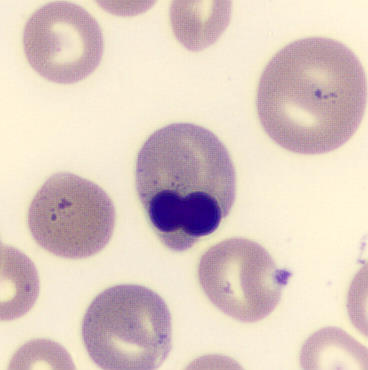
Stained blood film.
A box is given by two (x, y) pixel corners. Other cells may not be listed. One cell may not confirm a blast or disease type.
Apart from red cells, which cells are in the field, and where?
Erythroblast: (133, 119)-(239, 251)